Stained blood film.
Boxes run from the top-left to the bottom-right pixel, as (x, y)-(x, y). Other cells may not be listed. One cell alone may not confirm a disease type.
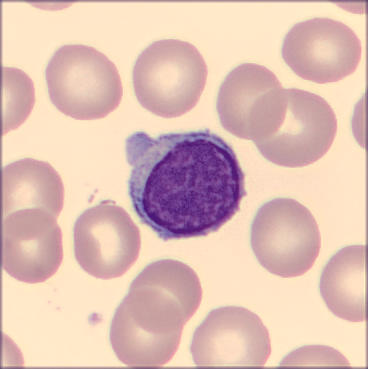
(126, 127)-(245, 240): lymphocyte